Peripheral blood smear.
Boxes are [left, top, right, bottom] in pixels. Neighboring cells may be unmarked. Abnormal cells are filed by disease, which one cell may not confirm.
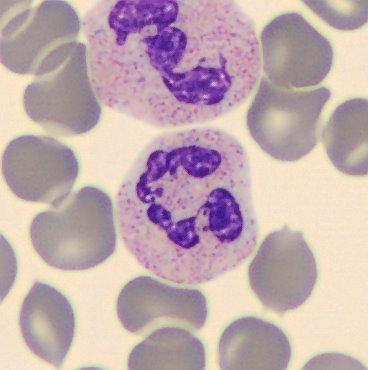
Neutrophil: [81, 0, 263, 130]
Neutrophil: [115, 125, 261, 287]